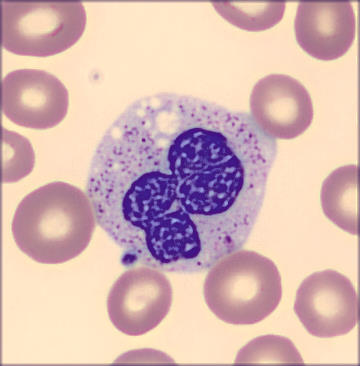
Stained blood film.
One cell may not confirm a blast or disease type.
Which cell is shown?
Neutrophil.